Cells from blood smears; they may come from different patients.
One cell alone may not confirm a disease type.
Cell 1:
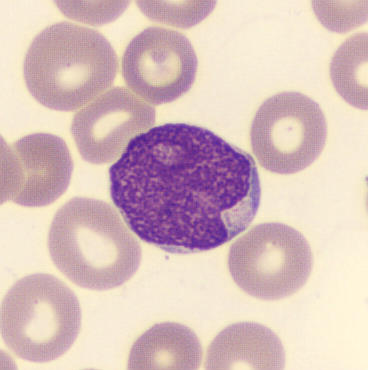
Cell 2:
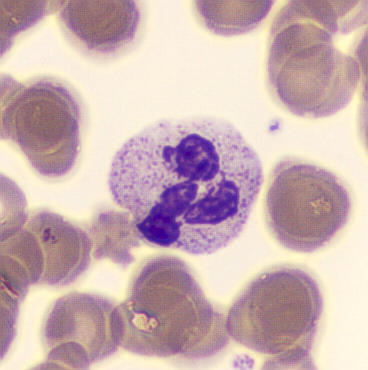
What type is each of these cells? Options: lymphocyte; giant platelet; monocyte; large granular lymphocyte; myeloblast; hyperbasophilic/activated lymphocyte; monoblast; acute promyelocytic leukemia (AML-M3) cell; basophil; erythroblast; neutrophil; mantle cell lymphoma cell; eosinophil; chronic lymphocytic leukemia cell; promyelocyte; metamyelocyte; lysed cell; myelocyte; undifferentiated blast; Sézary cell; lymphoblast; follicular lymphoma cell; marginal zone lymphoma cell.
Cell 1: monoblast or myeloblast (labeled differently on repeated readings)
Cell 2: neutrophil